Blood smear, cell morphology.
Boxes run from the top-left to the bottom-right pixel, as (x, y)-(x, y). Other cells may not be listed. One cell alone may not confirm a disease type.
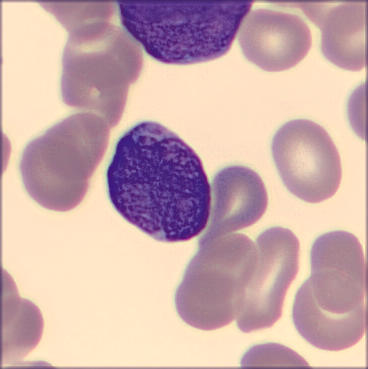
Myeloblast: (98, 0)-(251, 77)
Myeloblast: (105, 119)-(211, 243)